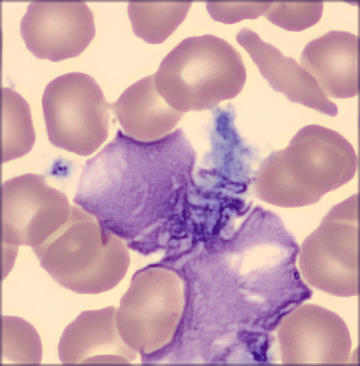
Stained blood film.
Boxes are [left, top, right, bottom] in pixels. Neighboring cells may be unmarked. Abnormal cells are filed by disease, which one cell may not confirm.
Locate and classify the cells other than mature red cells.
Lysed cell: [79, 122, 306, 349]